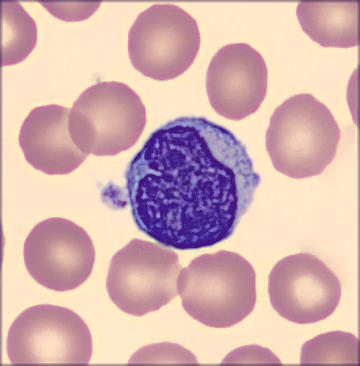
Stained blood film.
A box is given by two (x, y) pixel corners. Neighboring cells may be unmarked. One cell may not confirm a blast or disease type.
Follicular lymphoma cell: (123, 115)-(260, 252)